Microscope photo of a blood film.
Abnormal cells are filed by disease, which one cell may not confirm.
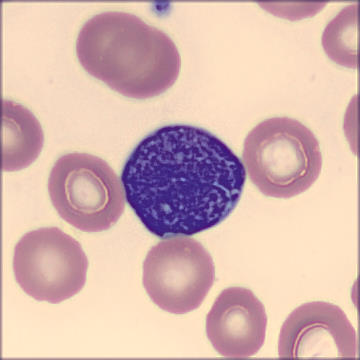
Classified as an undifferentiated blast.